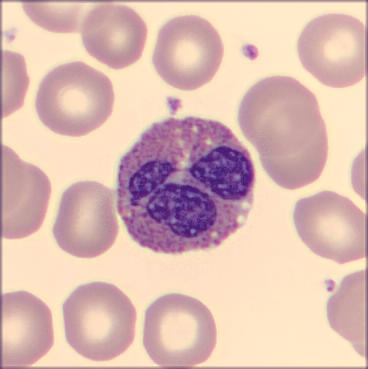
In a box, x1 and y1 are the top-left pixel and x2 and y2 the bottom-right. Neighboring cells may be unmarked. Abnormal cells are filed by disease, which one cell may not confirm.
Blood smear, cell morphology.
x1=113 y1=114 x2=256 y2=258: eosinophil